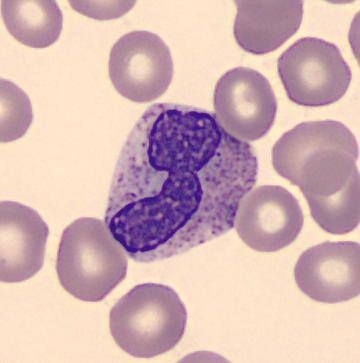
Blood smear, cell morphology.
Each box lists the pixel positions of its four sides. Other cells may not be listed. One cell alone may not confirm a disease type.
Metamyelocyte: left=101, top=101, right=257, bottom=263